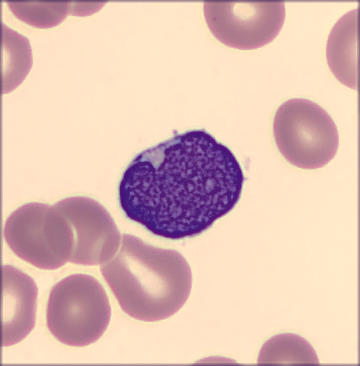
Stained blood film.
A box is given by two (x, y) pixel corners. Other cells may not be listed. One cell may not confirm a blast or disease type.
Lymphoblast: (117, 127)-(245, 239)